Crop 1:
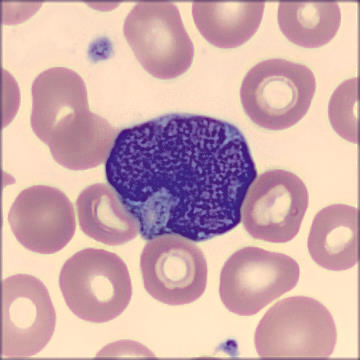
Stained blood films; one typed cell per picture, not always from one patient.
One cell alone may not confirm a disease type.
Myeloblast.
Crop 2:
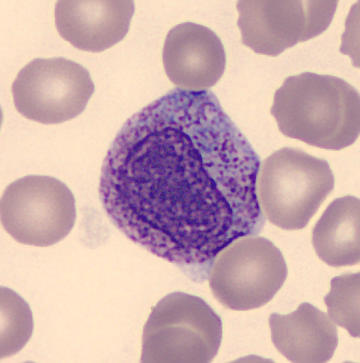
Myelocyte.